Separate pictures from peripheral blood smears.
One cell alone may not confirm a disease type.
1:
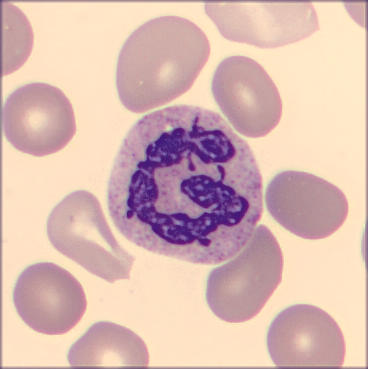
Neutrophil.
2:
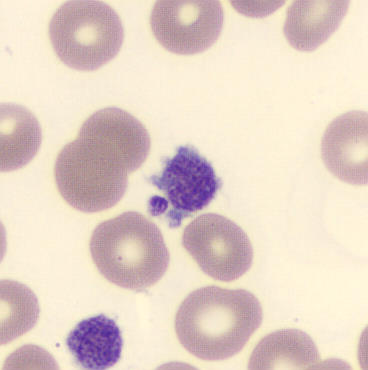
Giant platelet.
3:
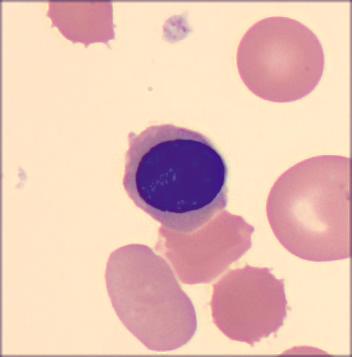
Erythroblast.
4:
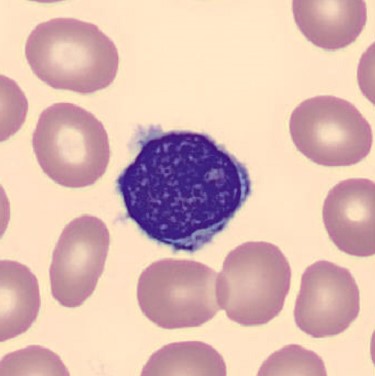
Lymphocyte.
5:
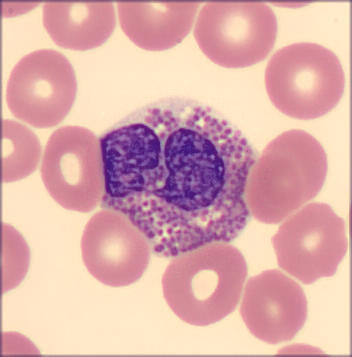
Eosinophil.
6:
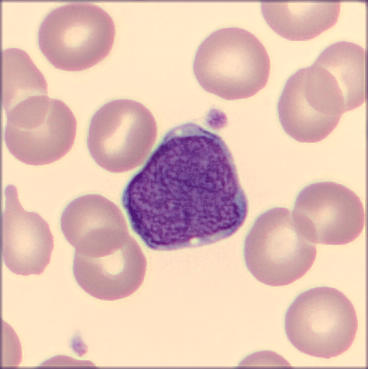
Sézary cell.